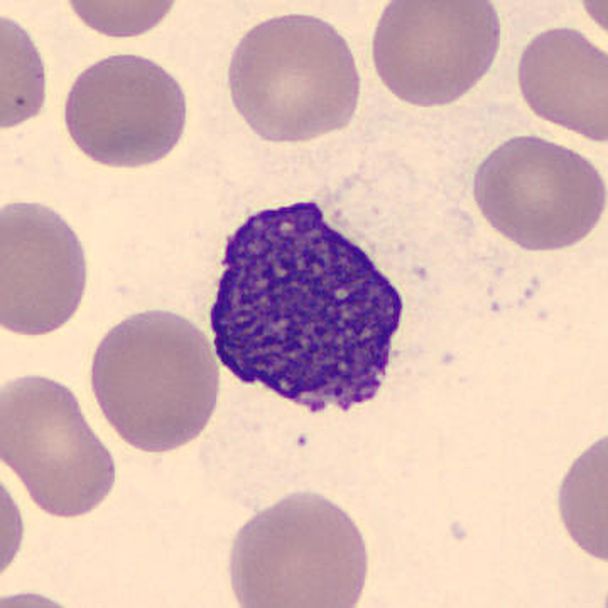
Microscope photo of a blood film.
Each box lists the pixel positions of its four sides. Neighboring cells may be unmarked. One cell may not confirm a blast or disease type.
left=209, top=199, right=404, bottom=413: lysed cell